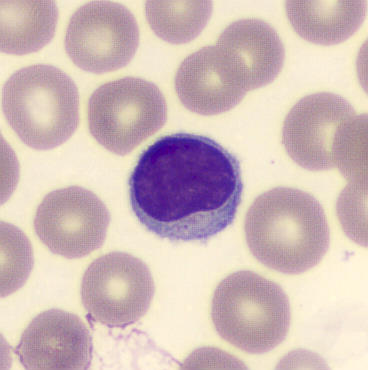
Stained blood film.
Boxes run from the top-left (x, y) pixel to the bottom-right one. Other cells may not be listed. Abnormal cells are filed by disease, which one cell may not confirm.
(127, 129) to (246, 246): lymphocyte